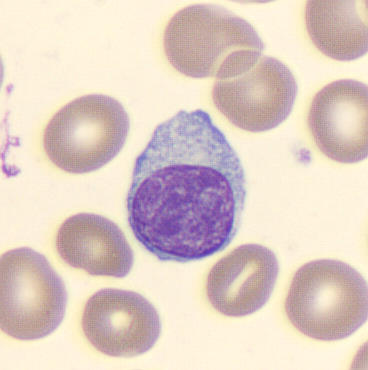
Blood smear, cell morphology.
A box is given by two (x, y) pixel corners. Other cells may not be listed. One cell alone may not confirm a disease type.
(123, 107)-(251, 265): chronic lymphocytic leukemia cell